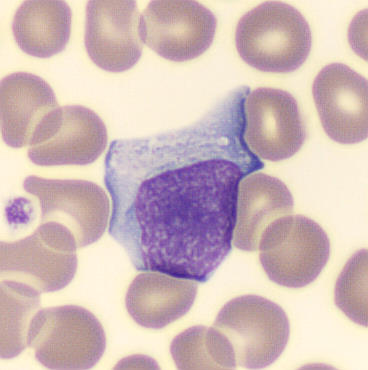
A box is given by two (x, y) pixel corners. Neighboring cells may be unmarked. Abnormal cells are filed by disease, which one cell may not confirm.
Blood smear, cell morphology.
Hyperbasophilic/activated lymphocyte: (101, 98)-(258, 288)